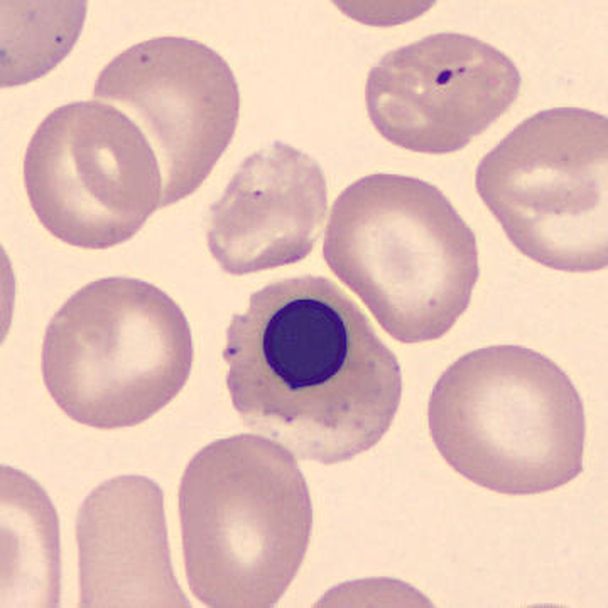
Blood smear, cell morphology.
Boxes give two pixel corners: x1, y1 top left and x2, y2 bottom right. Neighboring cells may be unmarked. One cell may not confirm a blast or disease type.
x1=221 y1=270 x2=402 y2=466: erythroblast